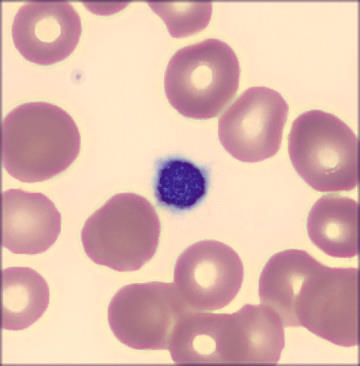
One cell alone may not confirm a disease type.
Stained blood film.
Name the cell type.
This is a giant platelet.